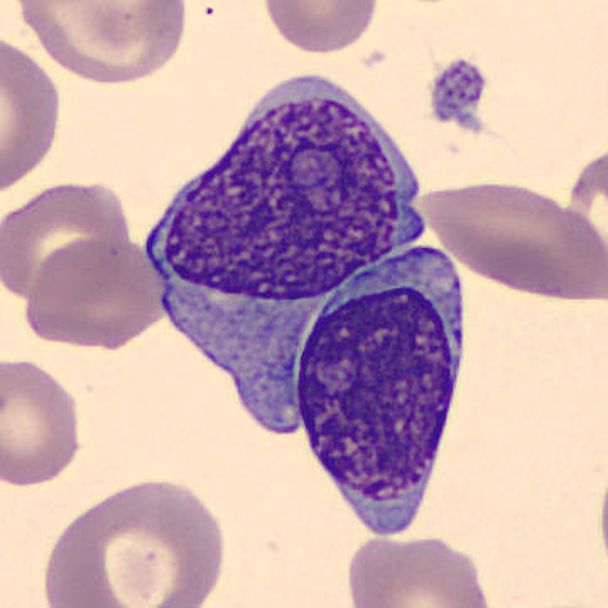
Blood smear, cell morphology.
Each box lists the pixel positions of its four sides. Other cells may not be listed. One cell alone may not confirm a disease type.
Myeloblast: left=144, top=75, right=439, bottom=438
Undifferentiated blast: left=299, top=246, right=464, bottom=535